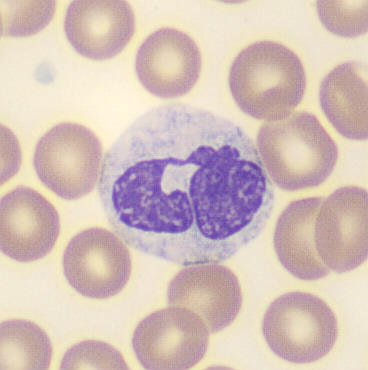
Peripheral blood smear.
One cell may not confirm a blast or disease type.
Cell type: monocyte.